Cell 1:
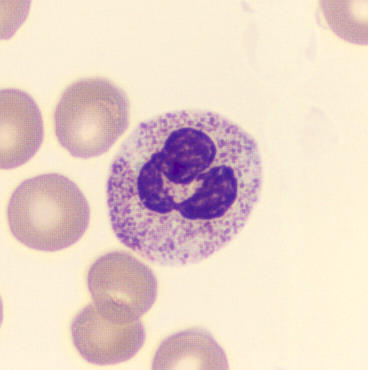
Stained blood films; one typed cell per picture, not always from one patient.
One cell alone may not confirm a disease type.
Neutrophil.
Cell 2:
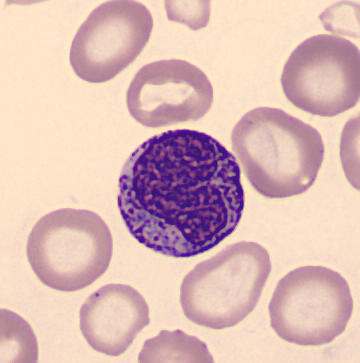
Metamyelocyte.
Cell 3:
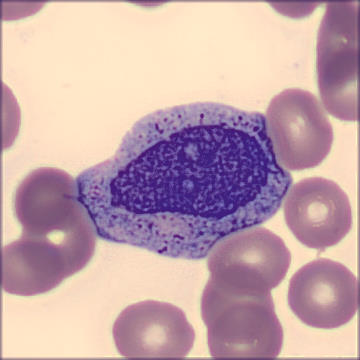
Acute promyelocytic leukemia (AML-M3) cell.
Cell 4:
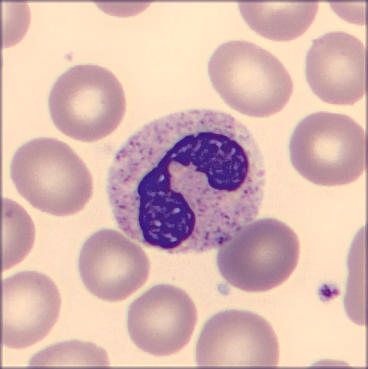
Neutrophil.
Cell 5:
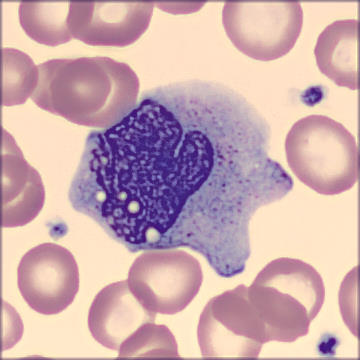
Monocyte.
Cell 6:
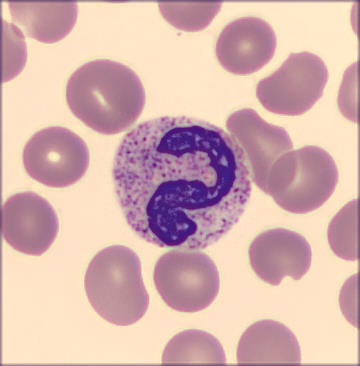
Neutrophil.